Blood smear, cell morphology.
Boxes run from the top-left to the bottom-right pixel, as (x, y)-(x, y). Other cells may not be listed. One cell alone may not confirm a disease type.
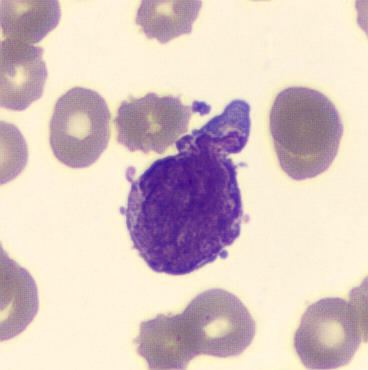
Acute promyelocytic leukemia (AML-M3) cell: (123, 141)-(247, 278)